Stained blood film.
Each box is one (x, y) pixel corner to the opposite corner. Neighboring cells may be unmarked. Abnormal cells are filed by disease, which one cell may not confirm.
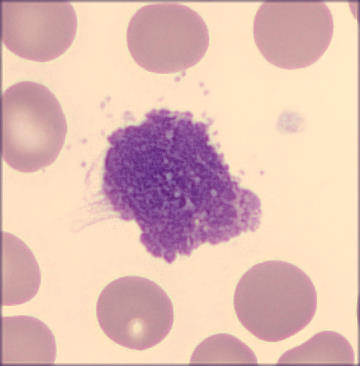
(98, 107) to (256, 262): lysed cell